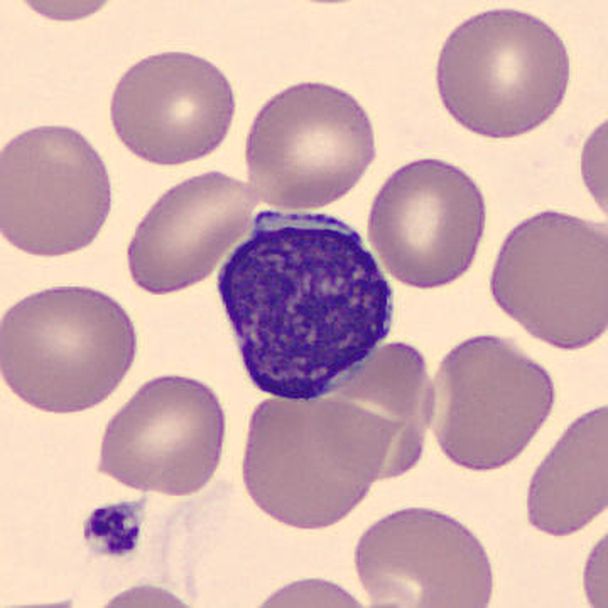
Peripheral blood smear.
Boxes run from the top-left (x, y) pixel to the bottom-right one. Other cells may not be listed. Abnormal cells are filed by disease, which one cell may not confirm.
Chronic lymphocytic leukemia cell: (218, 206) to (395, 398)